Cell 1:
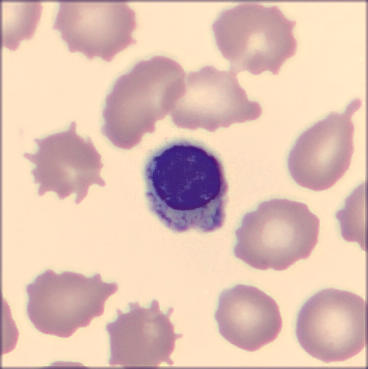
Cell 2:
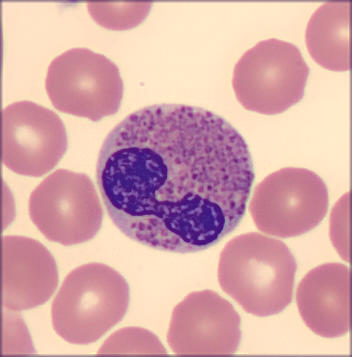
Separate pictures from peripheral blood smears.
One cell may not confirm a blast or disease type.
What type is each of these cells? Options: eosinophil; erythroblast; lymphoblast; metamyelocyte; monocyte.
Cell 1: erythroblast
Cell 2: eosinophil